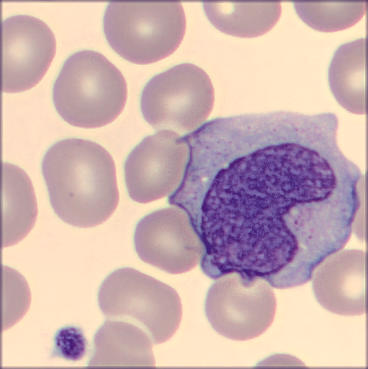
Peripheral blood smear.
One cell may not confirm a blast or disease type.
The cell is a monocyte.